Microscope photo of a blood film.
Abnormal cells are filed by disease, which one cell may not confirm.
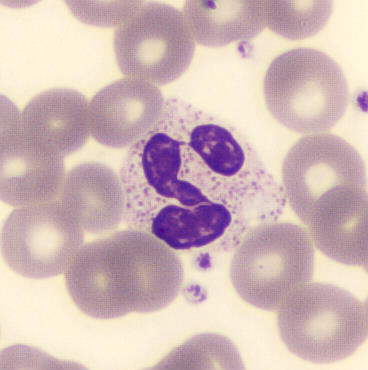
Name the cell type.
The cell is a neutrophil.